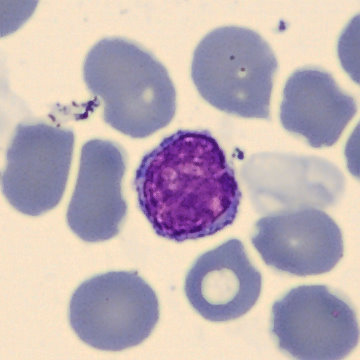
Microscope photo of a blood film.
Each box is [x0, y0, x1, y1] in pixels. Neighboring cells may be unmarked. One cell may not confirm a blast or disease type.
Chronic lymphocytic leukemia cell: [131, 127, 242, 245]